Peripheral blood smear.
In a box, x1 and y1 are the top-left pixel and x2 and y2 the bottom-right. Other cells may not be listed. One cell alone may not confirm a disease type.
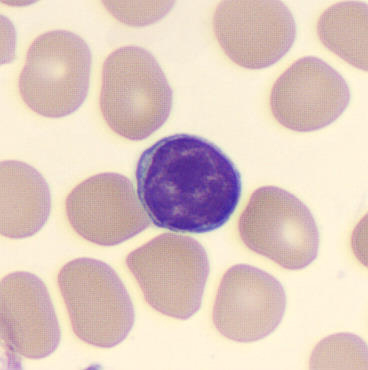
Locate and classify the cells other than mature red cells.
Chronic lymphocytic leukemia cell: x1=133 y1=130 x2=243 y2=236